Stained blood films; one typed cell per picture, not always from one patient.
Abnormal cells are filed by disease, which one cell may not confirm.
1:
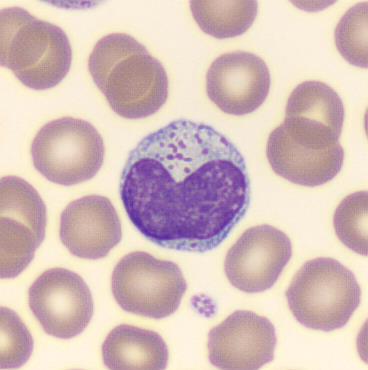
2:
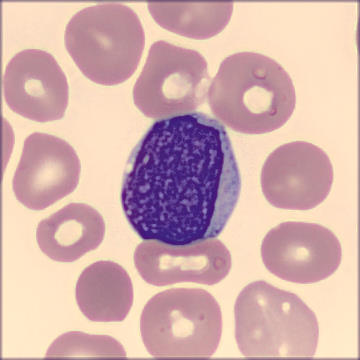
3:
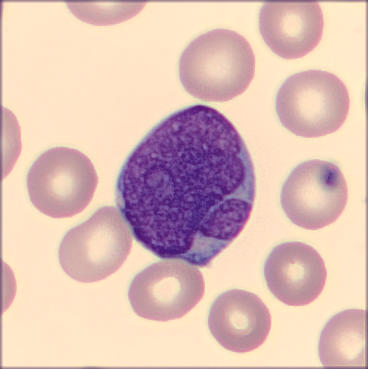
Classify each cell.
1: large granular lymphocyte
2: undifferentiated blast
3: lymphoblast